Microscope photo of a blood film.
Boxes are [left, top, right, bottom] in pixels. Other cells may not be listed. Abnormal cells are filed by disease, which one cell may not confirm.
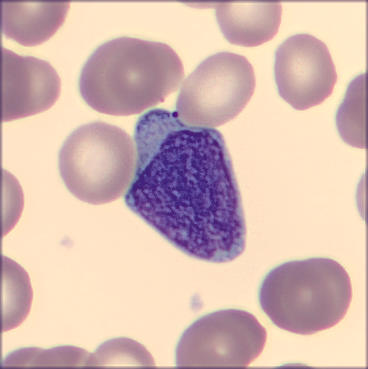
[123, 108, 248, 264]: myeloblast